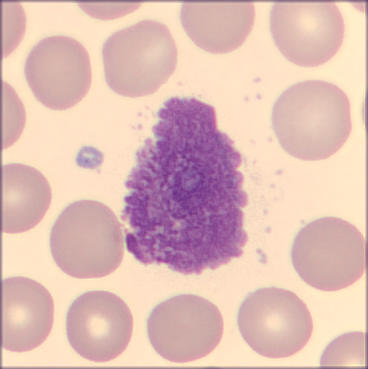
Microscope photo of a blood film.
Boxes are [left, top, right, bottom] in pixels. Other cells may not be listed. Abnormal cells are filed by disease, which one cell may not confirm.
[121, 99, 248, 275]: lysed cell